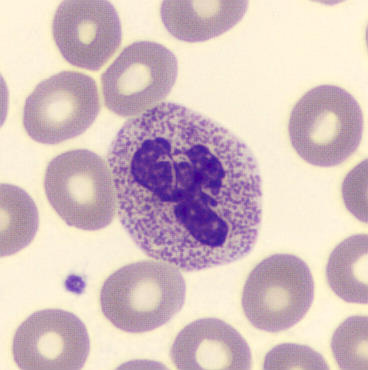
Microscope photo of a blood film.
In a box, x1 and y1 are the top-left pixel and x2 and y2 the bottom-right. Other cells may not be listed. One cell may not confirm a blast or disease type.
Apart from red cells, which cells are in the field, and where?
Neutrophil: x1=104 y1=100 x2=267 y2=274